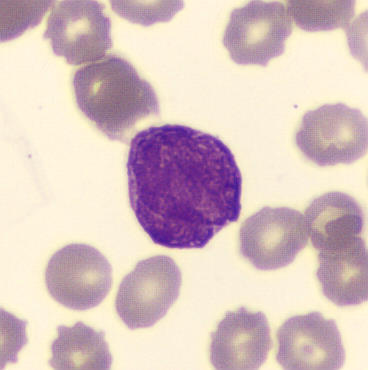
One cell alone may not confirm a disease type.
Microscope photo of a blood film.
This is an acute promyelocytic leukemia (AML-M3) cell.